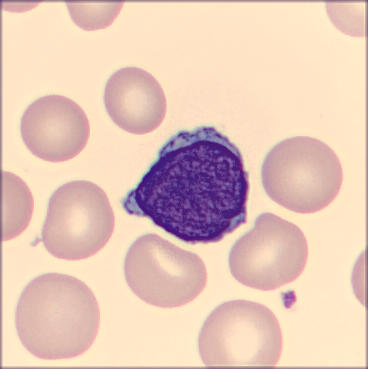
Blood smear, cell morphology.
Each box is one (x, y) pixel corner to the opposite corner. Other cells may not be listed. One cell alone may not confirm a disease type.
Sézary cell: (122, 123) to (251, 246)